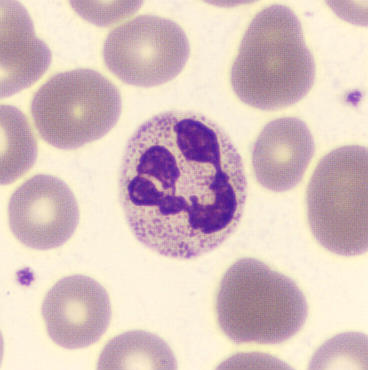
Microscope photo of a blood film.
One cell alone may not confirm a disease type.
Neutrophil.